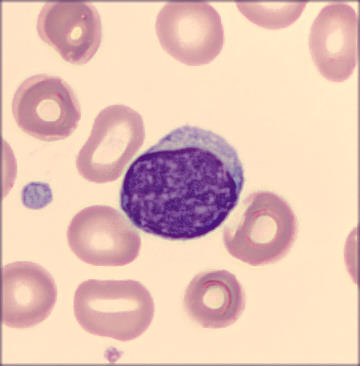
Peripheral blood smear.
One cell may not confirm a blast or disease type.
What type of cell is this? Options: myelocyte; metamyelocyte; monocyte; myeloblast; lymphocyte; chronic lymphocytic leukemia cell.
Chronic lymphocytic leukemia cell.